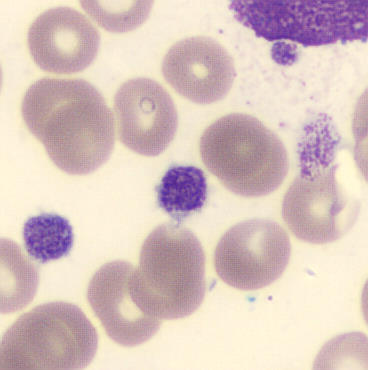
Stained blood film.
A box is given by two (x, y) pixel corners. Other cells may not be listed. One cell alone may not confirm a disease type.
Giant platelet: (145, 162)-(289, 218)